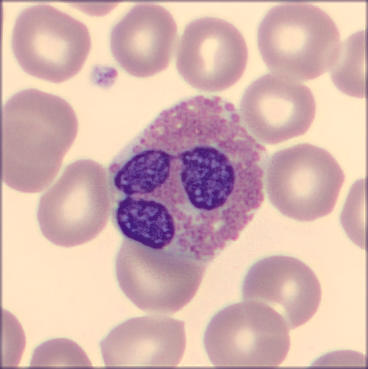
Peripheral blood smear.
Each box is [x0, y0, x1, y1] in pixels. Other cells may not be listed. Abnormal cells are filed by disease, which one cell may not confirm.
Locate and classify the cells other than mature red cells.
Eosinophil: [106, 96, 264, 290]